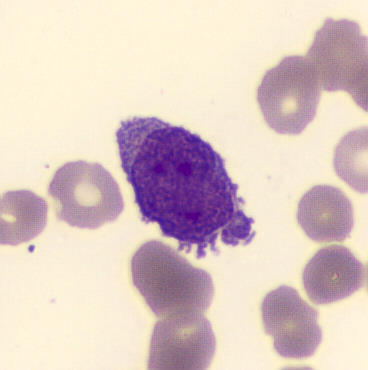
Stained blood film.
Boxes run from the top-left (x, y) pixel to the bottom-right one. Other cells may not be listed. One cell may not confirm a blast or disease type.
Acute promyelocytic leukemia (AML-M3) cell: (114, 112) to (249, 249)